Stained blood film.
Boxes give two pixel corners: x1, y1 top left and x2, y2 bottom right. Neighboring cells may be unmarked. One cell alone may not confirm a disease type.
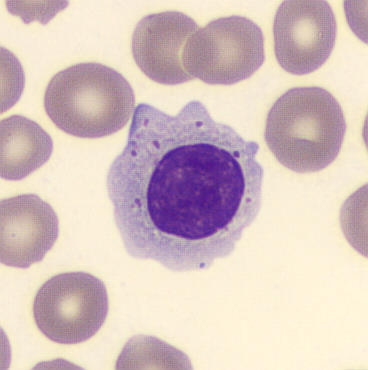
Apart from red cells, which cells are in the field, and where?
Large granular lymphocyte: x1=105 y1=102 x2=264 y2=273